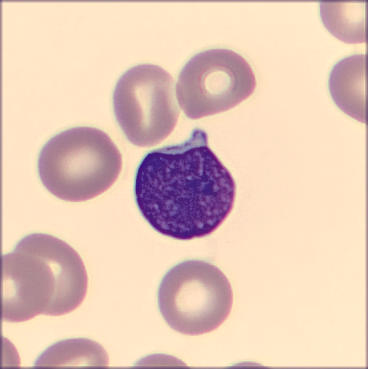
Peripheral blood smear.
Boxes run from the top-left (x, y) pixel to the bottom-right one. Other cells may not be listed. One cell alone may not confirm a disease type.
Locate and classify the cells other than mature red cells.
Lymphoblast: (132, 126) to (236, 240)